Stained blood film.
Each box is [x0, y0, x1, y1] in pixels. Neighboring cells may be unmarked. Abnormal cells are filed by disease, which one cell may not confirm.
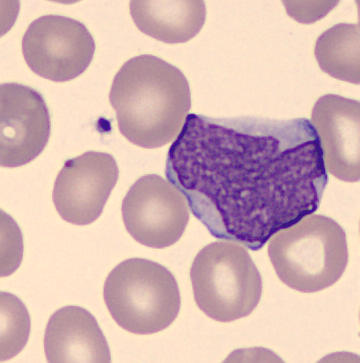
[164, 110, 328, 250]: mantle cell lymphoma cell